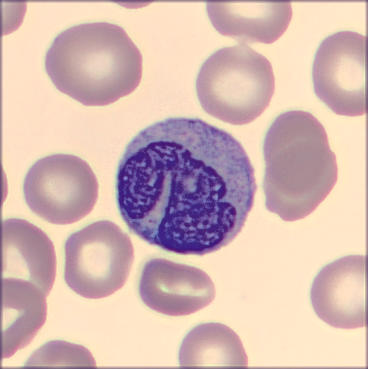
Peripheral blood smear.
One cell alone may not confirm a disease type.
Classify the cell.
The cell is a monocyte.